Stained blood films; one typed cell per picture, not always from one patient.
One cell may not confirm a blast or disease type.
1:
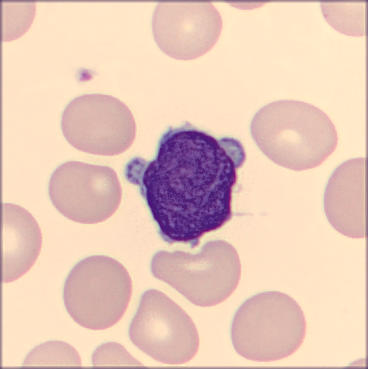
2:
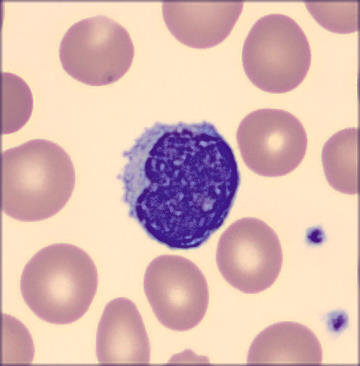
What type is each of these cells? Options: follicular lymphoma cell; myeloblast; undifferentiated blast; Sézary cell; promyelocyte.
1: Sézary cell
2: follicular lymphoma cell